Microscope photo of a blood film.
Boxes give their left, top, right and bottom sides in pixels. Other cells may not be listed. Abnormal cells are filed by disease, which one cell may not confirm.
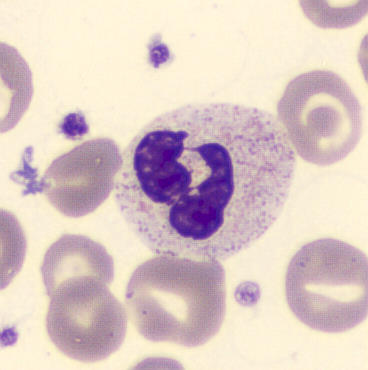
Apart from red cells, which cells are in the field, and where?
Neutrophil: left=116, top=100, right=295, bottom=262